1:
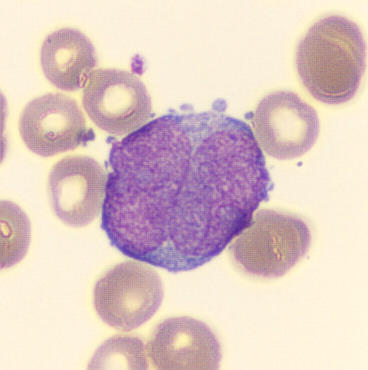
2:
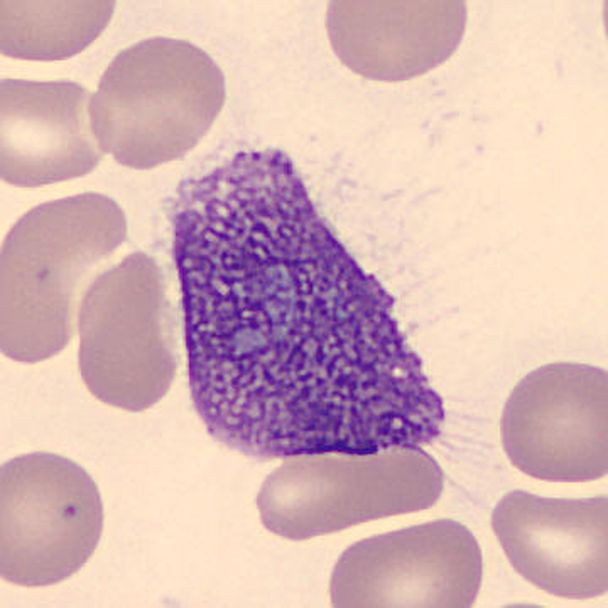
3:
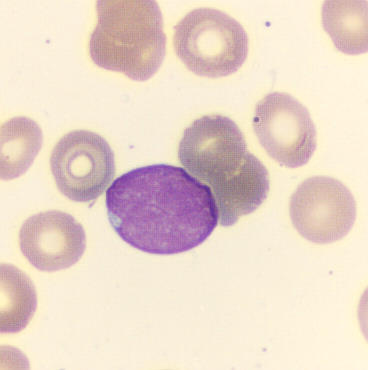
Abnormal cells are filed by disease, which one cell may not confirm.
Separate pictures from peripheral blood smears.
1: acute promyelocytic leukemia (AML-M3) cell
2: lysed cell
3: lymphoblast